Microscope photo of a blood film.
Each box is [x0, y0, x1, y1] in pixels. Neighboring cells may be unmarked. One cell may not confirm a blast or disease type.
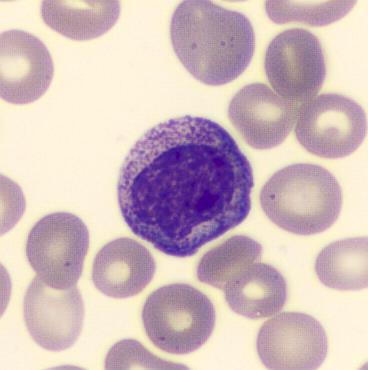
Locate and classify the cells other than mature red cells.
Myelocyte: [114, 113, 257, 259]